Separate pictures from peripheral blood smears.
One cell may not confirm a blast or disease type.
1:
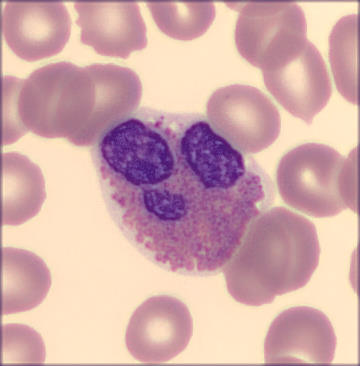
Eosinophil.
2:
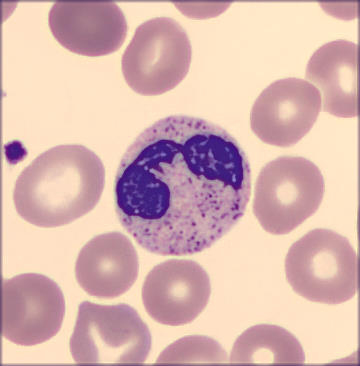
Neutrophil.
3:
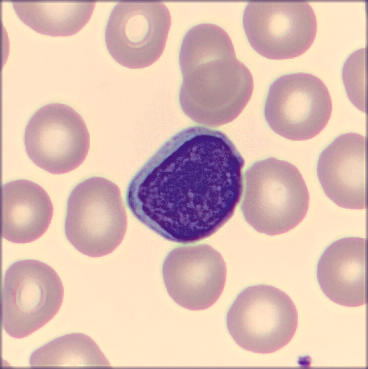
Chronic lymphocytic leukemia cell.